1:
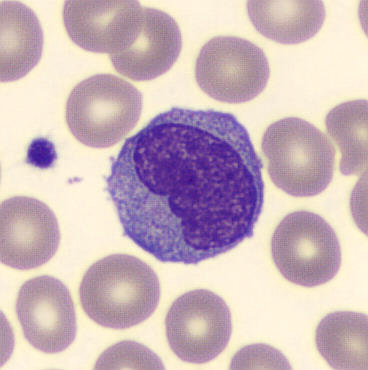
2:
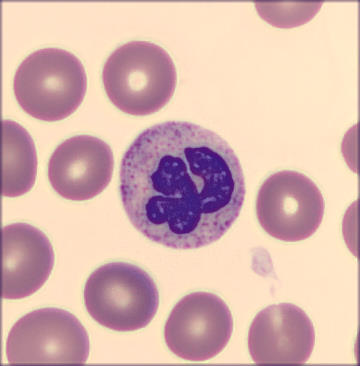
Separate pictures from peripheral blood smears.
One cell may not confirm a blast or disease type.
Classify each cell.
1: monocyte
2: neutrophil